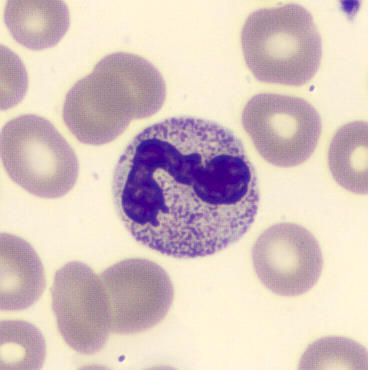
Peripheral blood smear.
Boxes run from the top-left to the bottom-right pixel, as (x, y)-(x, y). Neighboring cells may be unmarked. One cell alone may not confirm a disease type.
(111, 114)-(262, 262): neutrophil